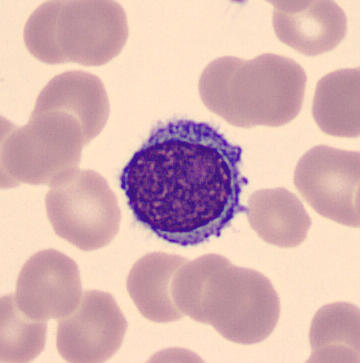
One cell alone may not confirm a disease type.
Stained blood film.
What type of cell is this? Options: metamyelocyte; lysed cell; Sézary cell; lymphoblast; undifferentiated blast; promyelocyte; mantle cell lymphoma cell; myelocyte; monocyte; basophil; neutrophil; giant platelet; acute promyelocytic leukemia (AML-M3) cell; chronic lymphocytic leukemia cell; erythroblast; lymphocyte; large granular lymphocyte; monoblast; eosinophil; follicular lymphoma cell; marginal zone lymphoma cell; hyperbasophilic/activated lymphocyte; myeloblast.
This is a marginal zone lymphoma cell.